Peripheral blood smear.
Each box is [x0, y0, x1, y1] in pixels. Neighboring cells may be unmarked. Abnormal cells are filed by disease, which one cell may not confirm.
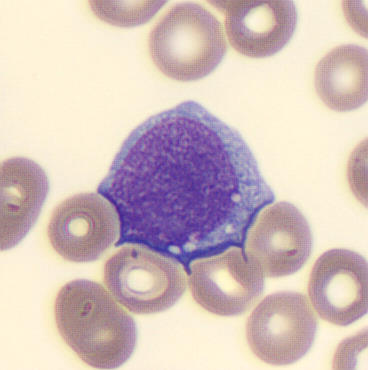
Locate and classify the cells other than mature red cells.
Undifferentiated blast: [95, 97, 276, 268]